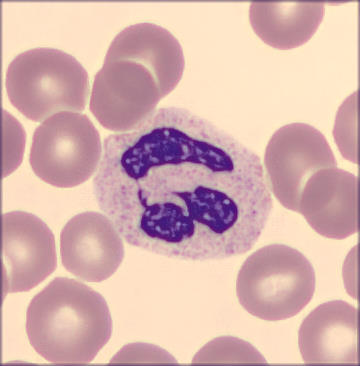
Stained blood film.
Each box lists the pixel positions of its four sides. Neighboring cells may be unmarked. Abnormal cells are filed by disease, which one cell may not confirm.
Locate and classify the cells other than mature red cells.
Neutrophil: left=93, top=106, right=272, bottom=262